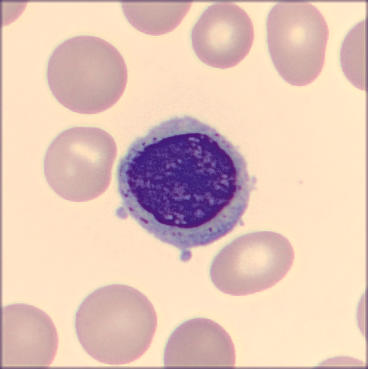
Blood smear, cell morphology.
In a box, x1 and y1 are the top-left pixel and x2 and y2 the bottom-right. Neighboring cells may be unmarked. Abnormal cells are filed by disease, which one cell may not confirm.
Large granular lymphocyte: x1=115 y1=114 x2=252 y2=249